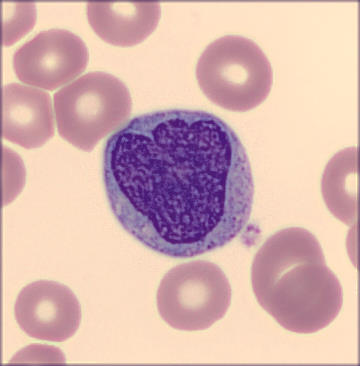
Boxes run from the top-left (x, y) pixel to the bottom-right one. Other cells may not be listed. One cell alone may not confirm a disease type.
Microscope photo of a blood film.
(100, 105) to (254, 258): monocyte